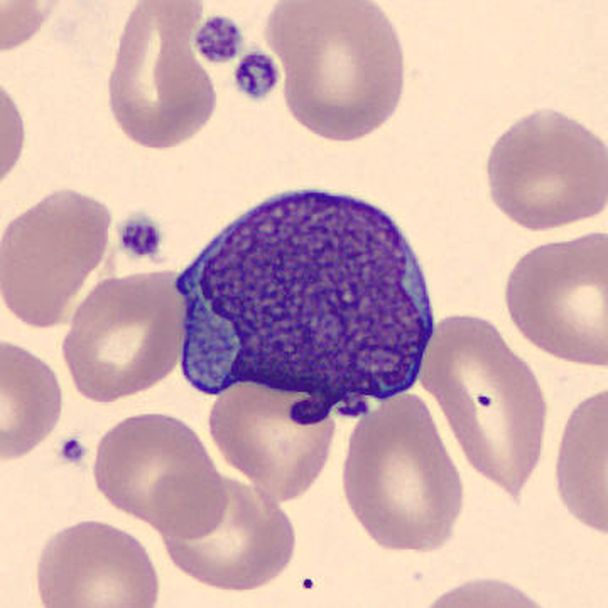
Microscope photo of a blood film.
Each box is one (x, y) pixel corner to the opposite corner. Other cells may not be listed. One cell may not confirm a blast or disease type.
Myeloblast: (176, 189) to (434, 423)